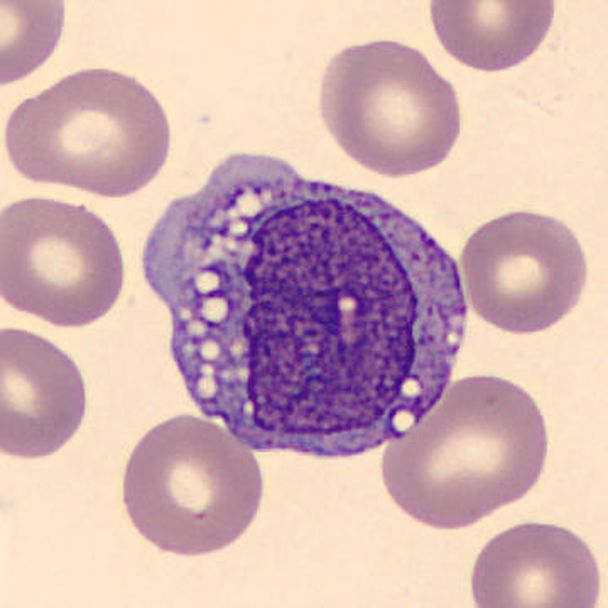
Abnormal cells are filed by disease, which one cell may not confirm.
Blood smear, cell morphology.
Monocyte.